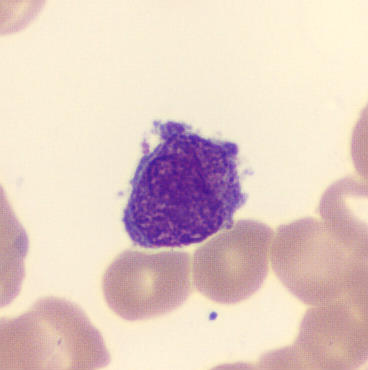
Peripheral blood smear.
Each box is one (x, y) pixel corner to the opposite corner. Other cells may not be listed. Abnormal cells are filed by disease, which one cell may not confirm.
(121, 120) to (246, 251): acute promyelocytic leukemia (AML-M3) cell